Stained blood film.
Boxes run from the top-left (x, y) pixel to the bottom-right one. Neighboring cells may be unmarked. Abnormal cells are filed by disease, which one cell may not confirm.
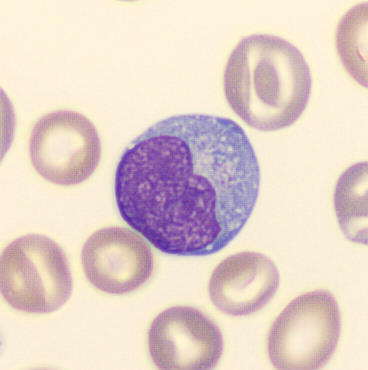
Hyperbasophilic/activated lymphocyte: (110, 108) to (265, 260)